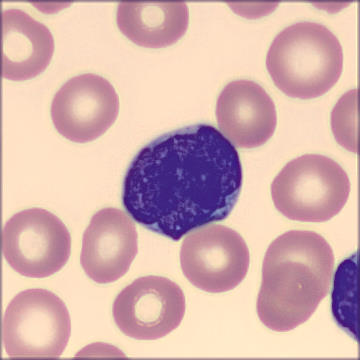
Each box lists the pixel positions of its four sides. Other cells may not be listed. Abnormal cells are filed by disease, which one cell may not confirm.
Blood smear, cell morphology.
left=120, top=120, right=244, bottom=242: undifferentiated blast